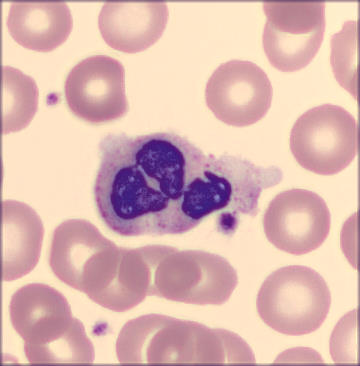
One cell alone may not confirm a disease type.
Blood smear, cell morphology.
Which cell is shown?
Neutrophil.